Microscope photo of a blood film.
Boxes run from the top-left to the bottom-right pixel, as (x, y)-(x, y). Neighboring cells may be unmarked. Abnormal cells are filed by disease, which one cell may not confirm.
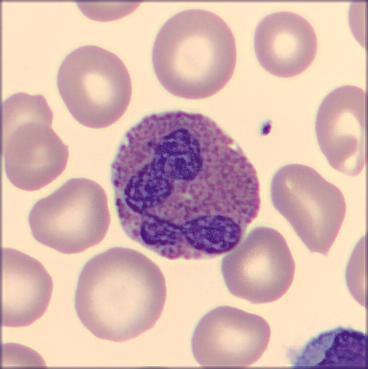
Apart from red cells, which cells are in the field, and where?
Eosinophil: (108, 106)-(260, 260)